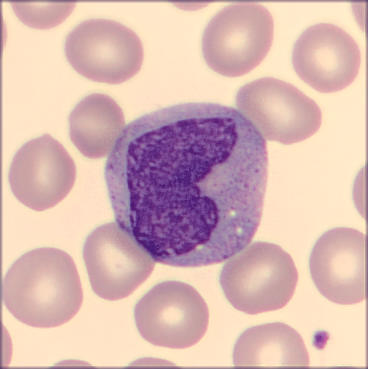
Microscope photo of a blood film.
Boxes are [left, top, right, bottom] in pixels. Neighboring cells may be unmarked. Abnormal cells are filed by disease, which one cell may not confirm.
[103, 100, 269, 268]: monocyte